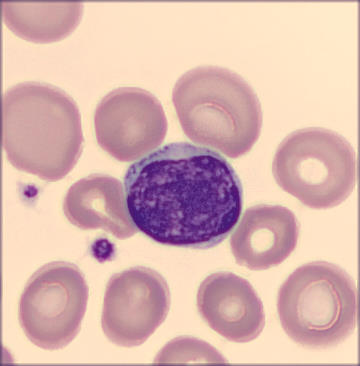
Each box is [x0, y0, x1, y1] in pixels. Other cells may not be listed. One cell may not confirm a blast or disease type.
Peripheral blood smear.
Chronic lymphocytic leukemia cell: [122, 139, 243, 248]